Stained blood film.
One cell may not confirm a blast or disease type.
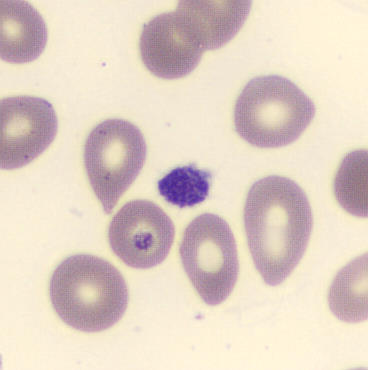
This is a giant platelet.